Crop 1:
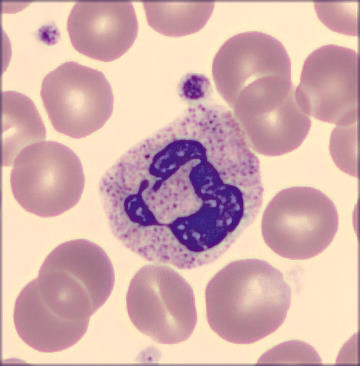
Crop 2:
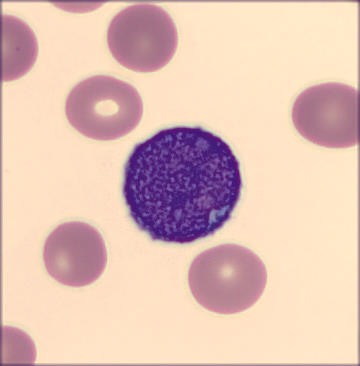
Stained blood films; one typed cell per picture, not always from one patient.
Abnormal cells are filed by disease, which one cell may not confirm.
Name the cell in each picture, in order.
Crop 1: neutrophil
Crop 2: lymphoblast